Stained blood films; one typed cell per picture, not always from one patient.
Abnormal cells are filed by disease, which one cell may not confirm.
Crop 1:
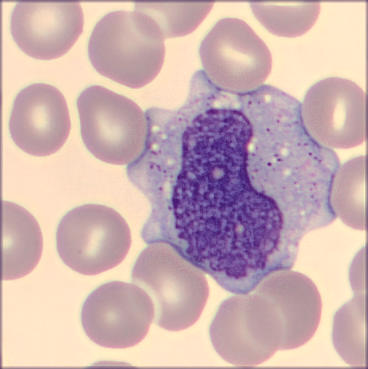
Monocyte.
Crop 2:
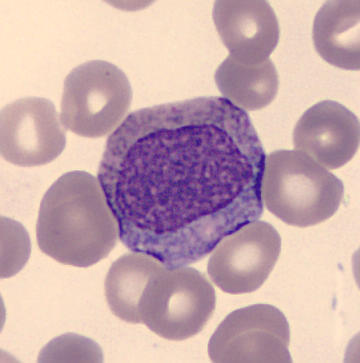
Promyelocyte or myelocyte (labeled differently on repeated readings).